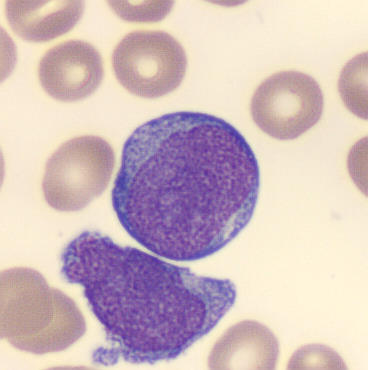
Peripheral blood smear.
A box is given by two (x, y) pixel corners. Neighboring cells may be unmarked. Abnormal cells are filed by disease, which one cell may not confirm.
(56, 231)-(239, 367): undifferentiated blast
(109, 108)-(263, 262): undifferentiated blast